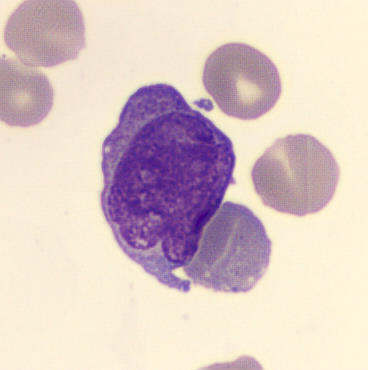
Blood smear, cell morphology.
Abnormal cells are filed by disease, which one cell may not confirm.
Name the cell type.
Acute promyelocytic leukemia (AML-M3) cell.